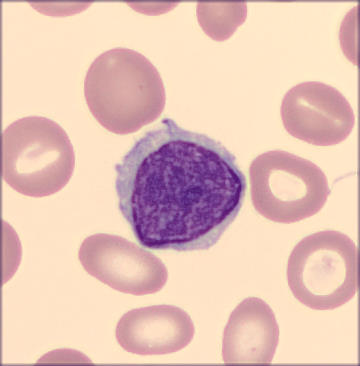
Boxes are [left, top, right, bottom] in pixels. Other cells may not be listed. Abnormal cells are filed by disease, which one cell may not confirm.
Blood smear, cell morphology.
Chronic lymphocytic leukemia cell: [112, 119, 245, 253]